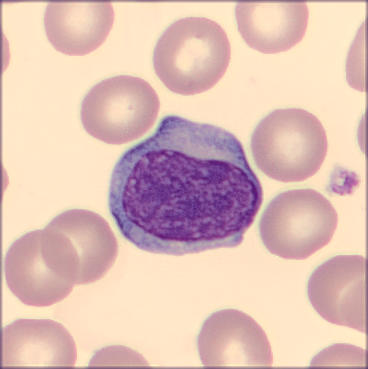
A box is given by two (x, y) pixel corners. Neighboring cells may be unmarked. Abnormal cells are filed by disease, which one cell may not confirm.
Blood smear, cell morphology.
Hyperbasophilic/activated lymphocyte: (106, 115)-(263, 259)